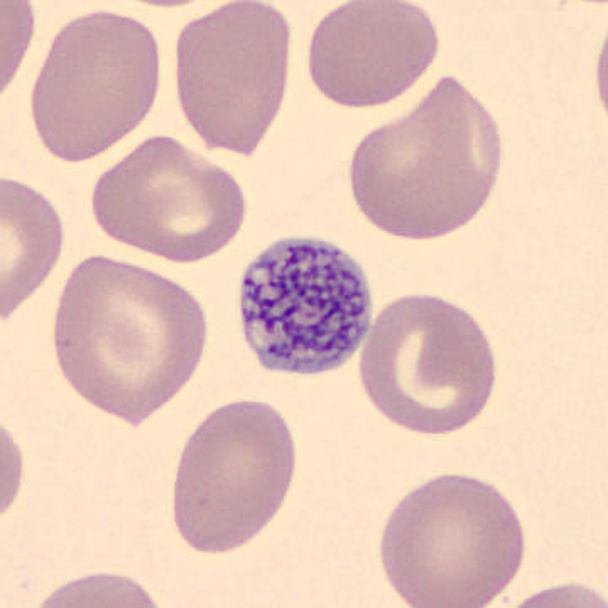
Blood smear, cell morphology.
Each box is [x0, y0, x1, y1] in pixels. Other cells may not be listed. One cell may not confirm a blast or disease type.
Giant platelet: [239, 237, 374, 375]